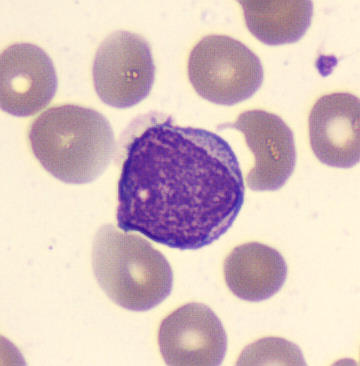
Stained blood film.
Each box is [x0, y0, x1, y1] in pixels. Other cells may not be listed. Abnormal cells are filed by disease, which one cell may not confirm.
Lymphocyte: [112, 106, 245, 254]